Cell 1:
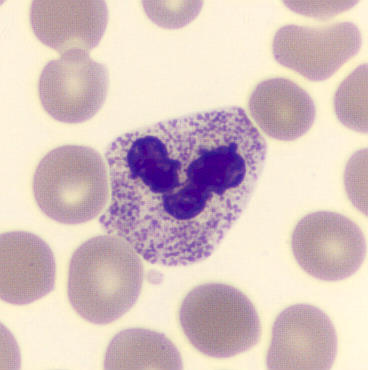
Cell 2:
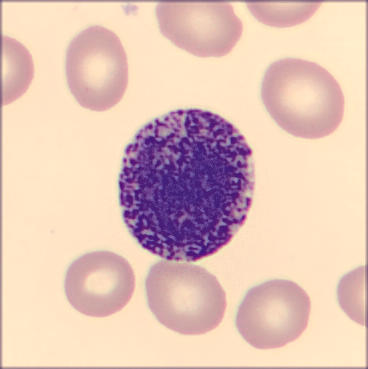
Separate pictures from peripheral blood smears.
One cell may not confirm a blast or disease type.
Cell 1: neutrophil
Cell 2: basophil